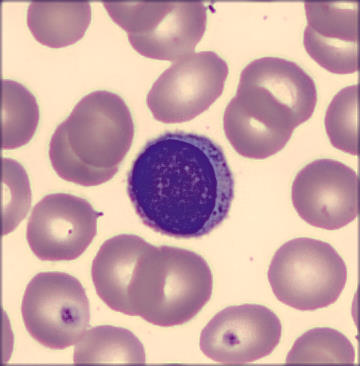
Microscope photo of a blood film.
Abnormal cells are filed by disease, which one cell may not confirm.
Cell type: large granular lymphocyte.